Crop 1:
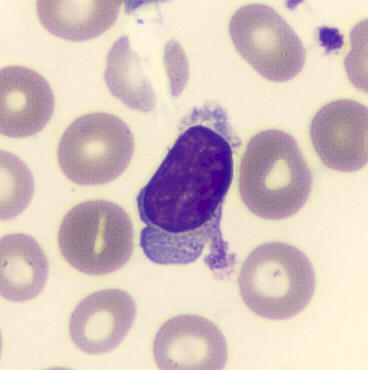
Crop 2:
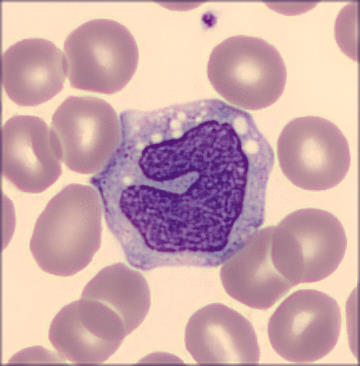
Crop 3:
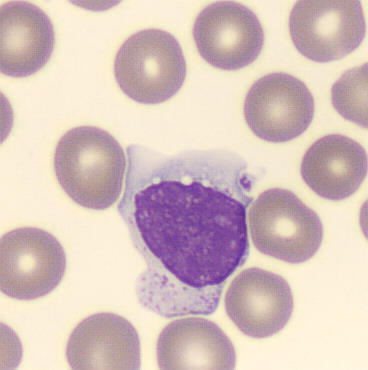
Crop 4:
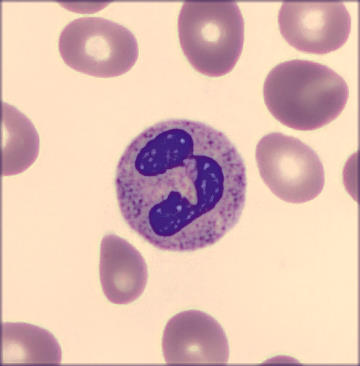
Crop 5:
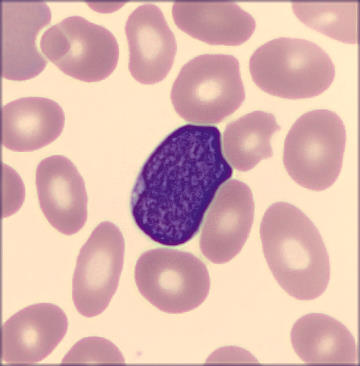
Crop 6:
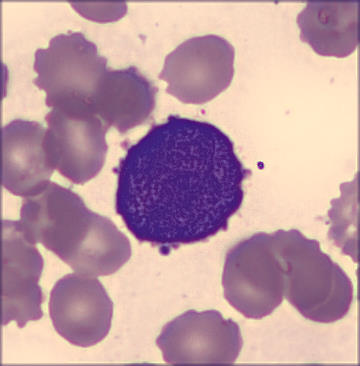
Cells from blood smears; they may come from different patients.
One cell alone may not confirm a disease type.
Crop 1: large granular lymphocyte
Crop 2: monocyte
Crop 3: large granular lymphocyte
Crop 4: neutrophil
Crop 5: lymphoblast
Crop 6: acute promyelocytic leukemia (AML-M3) cell